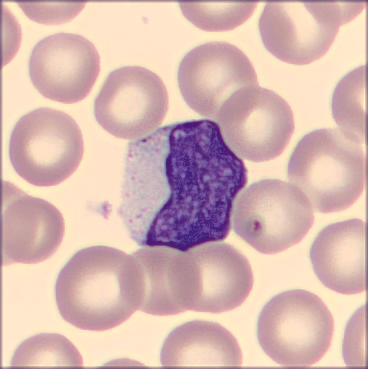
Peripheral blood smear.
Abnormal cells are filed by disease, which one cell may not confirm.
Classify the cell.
The cell is a large granular lymphocyte.